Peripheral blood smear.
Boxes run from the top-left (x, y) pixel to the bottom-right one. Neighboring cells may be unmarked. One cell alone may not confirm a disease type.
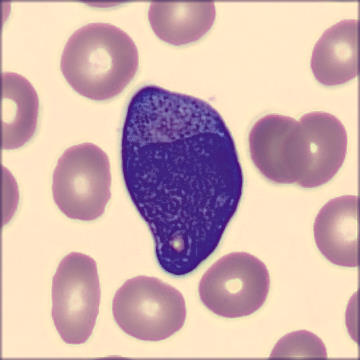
Acute promyelocytic leukemia (AML-M3) cell: (117, 83) to (246, 278)